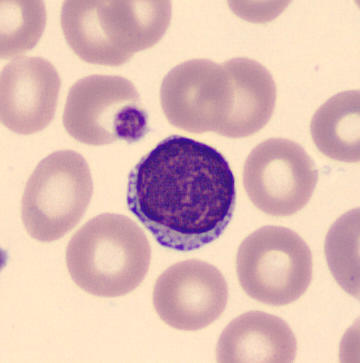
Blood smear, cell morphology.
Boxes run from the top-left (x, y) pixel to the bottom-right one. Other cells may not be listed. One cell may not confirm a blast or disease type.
Chronic lymphocytic leukemia cell: (126, 133) to (237, 253)